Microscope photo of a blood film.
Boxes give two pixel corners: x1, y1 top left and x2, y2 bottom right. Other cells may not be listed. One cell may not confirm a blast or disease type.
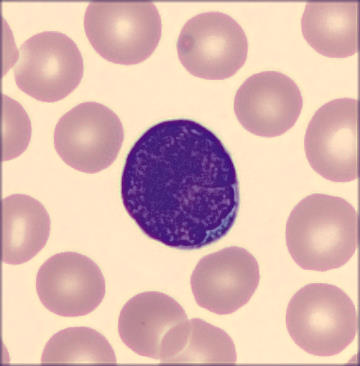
x1=118 y1=118 x2=242 y2=251: Sézary cell